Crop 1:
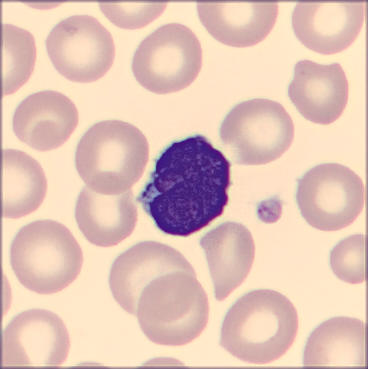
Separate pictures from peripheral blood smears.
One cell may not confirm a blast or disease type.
Sézary cell.
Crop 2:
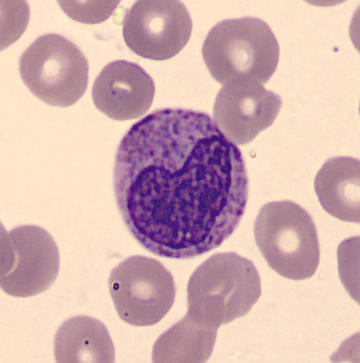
Metamyelocyte.